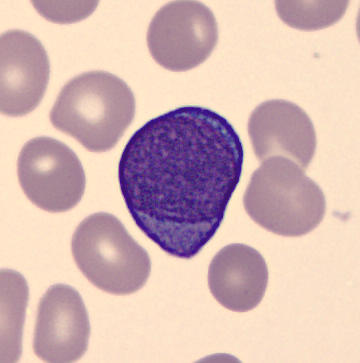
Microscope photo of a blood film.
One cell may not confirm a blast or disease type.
The cell is an undifferentiated blast.